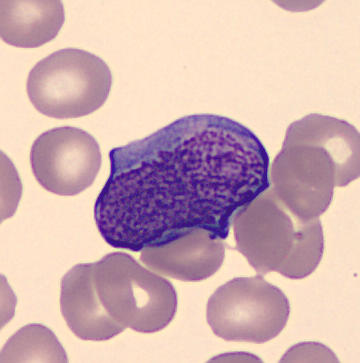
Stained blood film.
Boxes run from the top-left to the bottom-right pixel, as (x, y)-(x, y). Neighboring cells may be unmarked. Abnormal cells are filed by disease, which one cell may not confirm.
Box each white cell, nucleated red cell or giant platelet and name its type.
Myeloblast: (93, 113)-(269, 257)